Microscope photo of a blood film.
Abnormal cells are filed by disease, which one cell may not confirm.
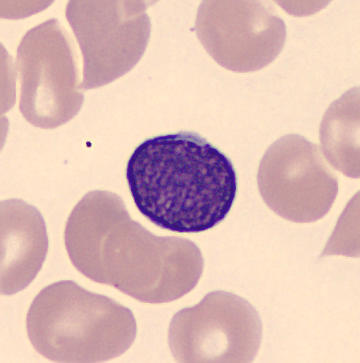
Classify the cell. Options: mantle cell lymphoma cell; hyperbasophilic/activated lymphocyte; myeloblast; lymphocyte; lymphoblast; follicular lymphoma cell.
This is a lymphocyte.